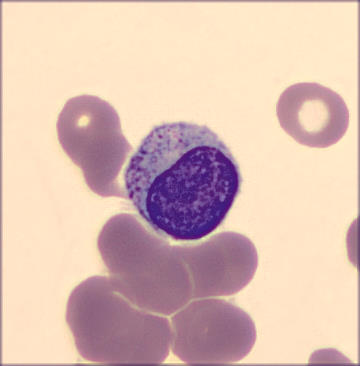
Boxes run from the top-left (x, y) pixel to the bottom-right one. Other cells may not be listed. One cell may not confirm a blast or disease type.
Stained blood film.
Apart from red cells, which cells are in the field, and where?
Large granular lymphocyte: (125, 118) to (241, 240)